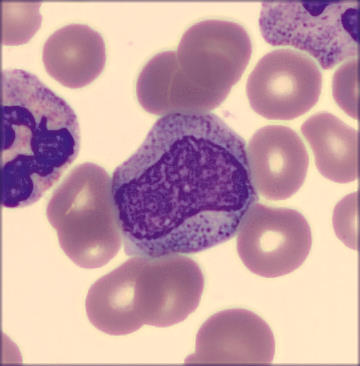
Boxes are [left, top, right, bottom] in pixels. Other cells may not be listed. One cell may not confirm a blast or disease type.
Blood smear, cell morphology.
[109, 111, 258, 258]: metamyelocyte